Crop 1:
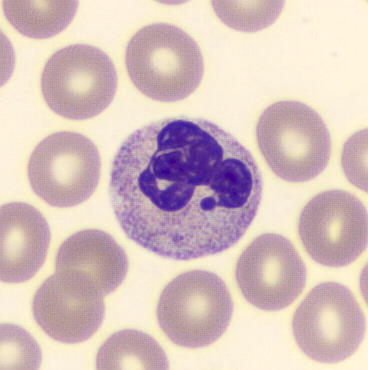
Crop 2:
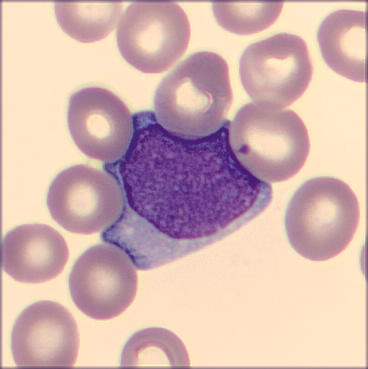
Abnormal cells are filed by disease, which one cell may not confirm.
Separate pictures from peripheral blood smears.
Crop 1: neutrophil
Crop 2: myeloblast